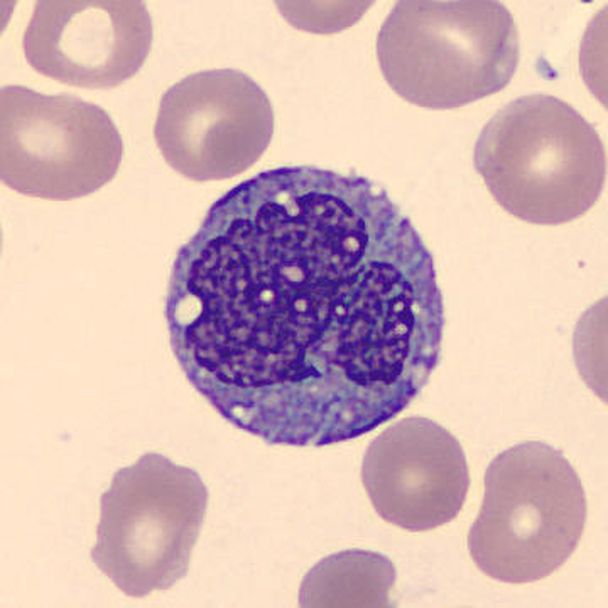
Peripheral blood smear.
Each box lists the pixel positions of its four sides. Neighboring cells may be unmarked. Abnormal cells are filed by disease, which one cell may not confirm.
Monoblast: left=159, top=161, right=451, bottom=452